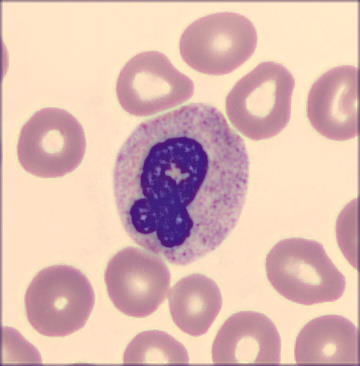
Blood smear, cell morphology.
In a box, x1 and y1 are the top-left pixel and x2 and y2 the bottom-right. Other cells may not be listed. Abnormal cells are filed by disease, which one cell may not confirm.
Neutrophil: x1=111 y1=103 x2=251 y2=266